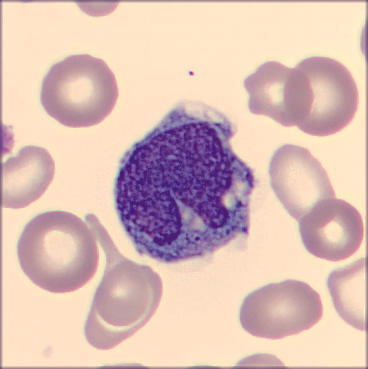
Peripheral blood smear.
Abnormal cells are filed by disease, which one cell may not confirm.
This is a monocyte.